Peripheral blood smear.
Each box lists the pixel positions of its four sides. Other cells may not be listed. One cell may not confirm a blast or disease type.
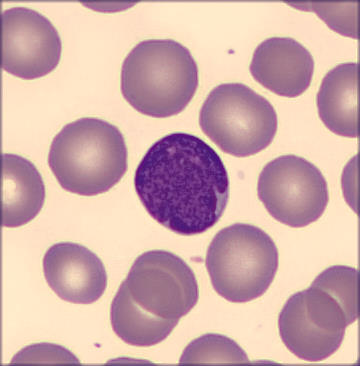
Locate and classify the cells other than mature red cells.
Follicular lymphoma cell: left=132, top=131, right=229, bottom=236